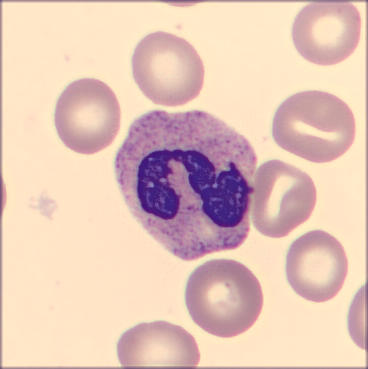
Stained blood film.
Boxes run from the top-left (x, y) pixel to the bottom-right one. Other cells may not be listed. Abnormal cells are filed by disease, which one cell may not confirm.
(114, 106) to (257, 261): neutrophil